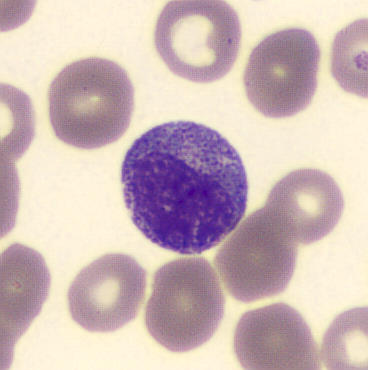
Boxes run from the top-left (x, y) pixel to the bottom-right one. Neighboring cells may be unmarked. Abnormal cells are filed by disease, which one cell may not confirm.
Blood smear, cell morphology.
Promyelocyte: (118, 118) to (251, 255)